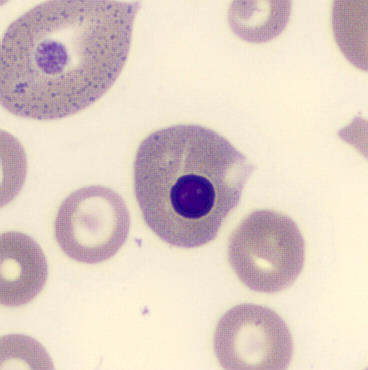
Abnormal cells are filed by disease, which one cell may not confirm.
Microscope photo of a blood film.
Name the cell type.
This is an erythroblast.